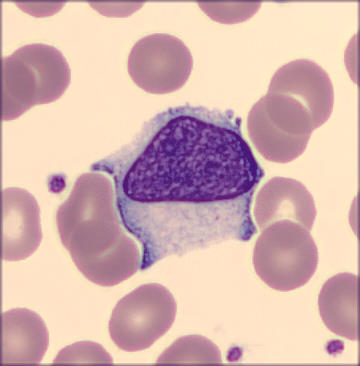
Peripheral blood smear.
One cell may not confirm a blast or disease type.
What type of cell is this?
This is a hyperbasophilic/activated lymphocyte.